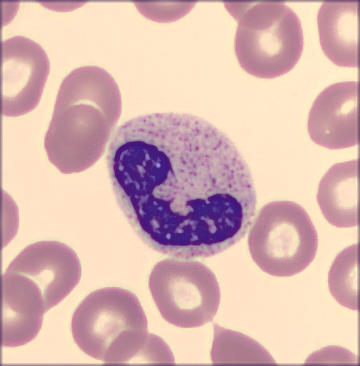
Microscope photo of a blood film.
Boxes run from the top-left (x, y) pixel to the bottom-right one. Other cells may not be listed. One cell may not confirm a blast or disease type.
Neutrophil: (106, 110) to (257, 261)